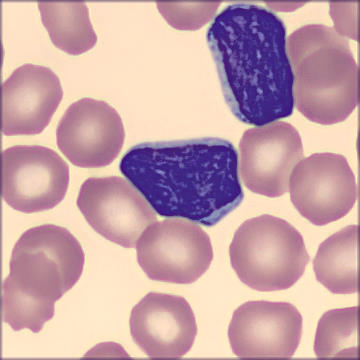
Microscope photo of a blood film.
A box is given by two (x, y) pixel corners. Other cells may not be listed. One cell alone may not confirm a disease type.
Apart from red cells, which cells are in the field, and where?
Chronic lymphocytic leukemia cell: (120, 133)-(245, 227)
Chronic lymphocytic leukemia cell: (205, 2)-(293, 126)